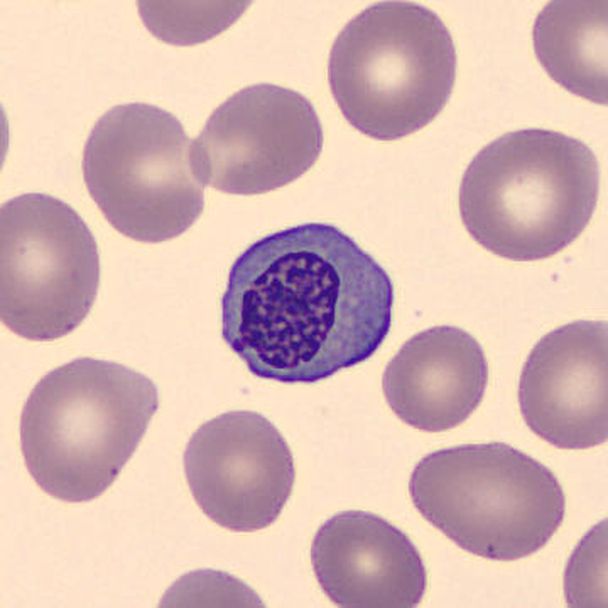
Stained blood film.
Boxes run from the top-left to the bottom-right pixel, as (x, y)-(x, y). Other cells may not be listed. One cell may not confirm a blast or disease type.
(218, 219)-(396, 387): erythroblast